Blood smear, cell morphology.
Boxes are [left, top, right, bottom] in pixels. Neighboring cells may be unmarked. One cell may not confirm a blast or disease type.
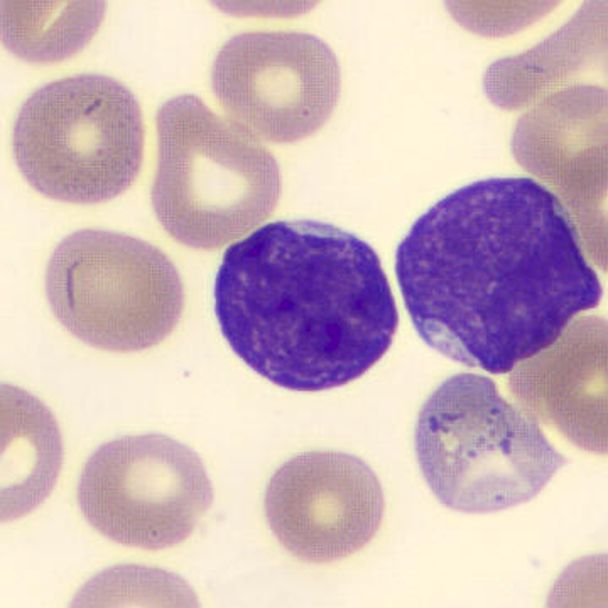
Myeloblast: [210, 215, 401, 396]
Undifferentiated blast: [392, 172, 599, 375]